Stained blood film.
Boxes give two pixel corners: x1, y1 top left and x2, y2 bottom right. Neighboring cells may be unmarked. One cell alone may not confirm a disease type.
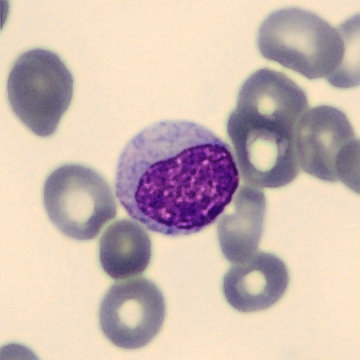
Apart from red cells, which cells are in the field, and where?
Lymphocyte: x1=112 y1=116 x2=239 y2=238